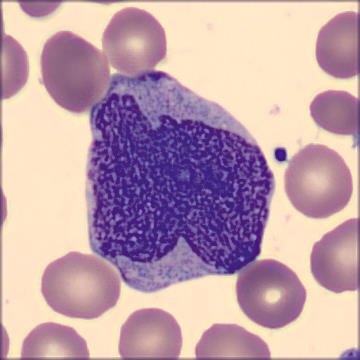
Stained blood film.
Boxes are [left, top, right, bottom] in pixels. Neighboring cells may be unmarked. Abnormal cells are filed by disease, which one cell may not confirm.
Acute promyelocytic leukemia (AML-M3) cell: [83, 63, 272, 293]